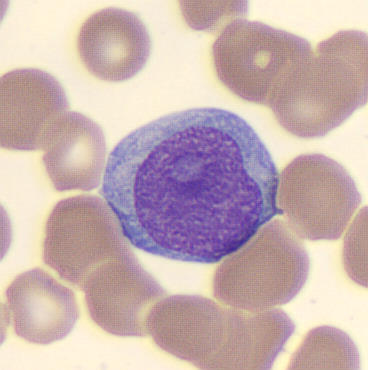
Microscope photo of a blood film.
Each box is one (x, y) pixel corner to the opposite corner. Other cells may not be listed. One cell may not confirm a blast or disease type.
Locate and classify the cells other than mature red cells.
Monoblast: (101, 103) to (281, 266)